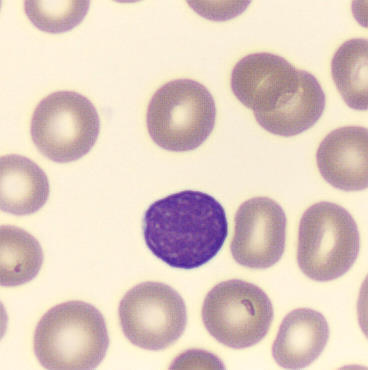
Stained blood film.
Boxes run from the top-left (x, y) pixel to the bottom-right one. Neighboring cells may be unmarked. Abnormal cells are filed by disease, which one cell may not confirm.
Follicular lymphoma cell: (140, 188) to (229, 271)